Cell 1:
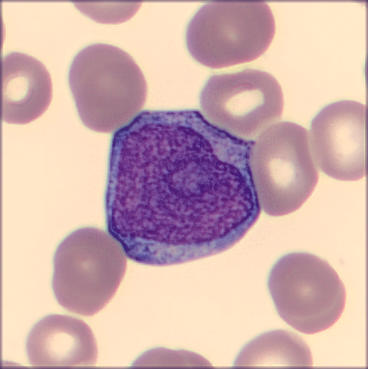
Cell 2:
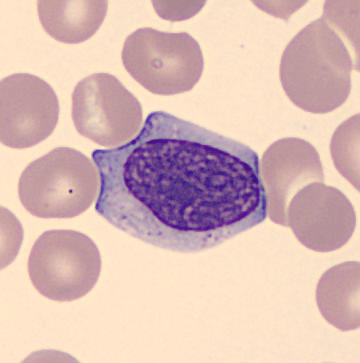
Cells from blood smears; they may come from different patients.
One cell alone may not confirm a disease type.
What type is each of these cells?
Cell 1: myeloblast
Cell 2: hyperbasophilic/activated lymphocyte